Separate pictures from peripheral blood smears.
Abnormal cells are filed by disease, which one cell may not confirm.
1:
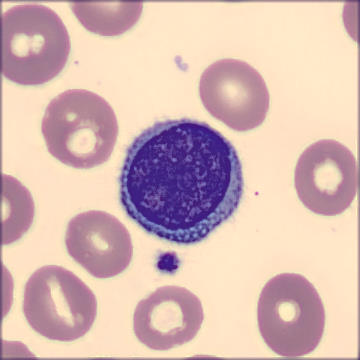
Mantle cell lymphoma cell.
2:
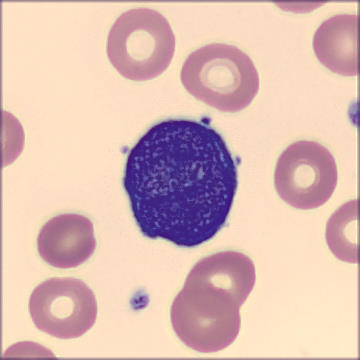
Acute promyelocytic leukemia (AML-M3) cell.
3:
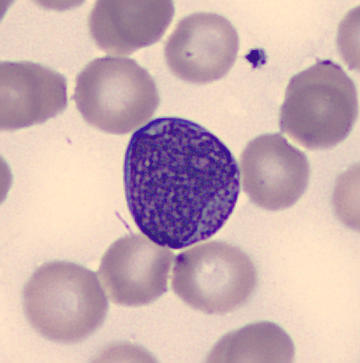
Monoblast.
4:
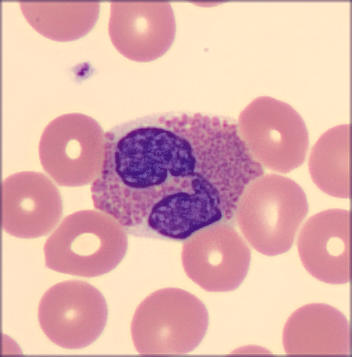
Eosinophil.
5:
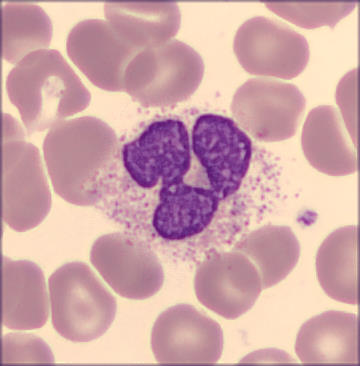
Lysed cell.
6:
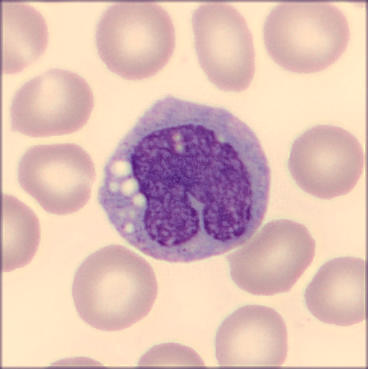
Monocyte.
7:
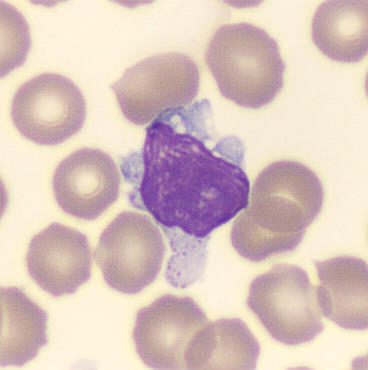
Large granular lymphocyte.
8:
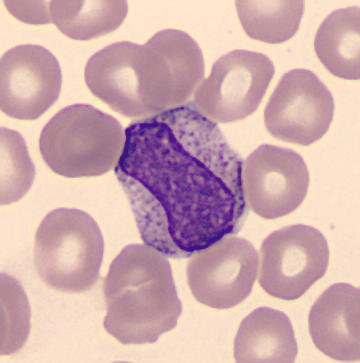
Metamyelocyte.